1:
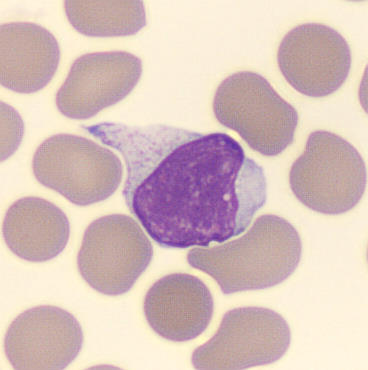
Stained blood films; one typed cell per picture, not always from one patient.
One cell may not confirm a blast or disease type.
Large granular lymphocyte.
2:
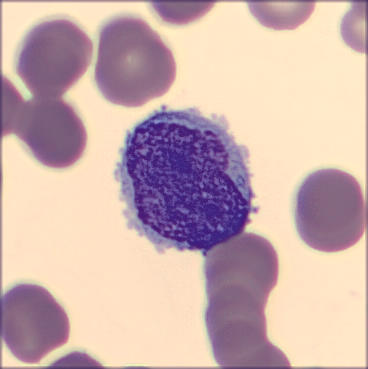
Lymphoblast.
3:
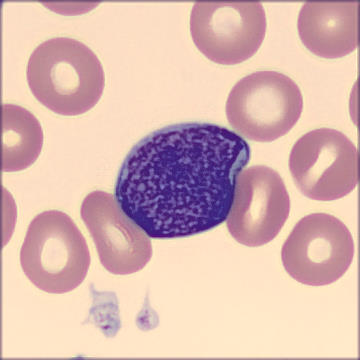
Undifferentiated blast.
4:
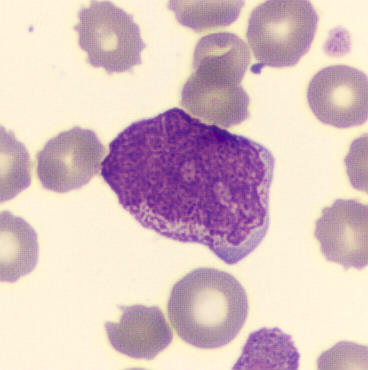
Acute promyelocytic leukemia (AML-M3) cell.